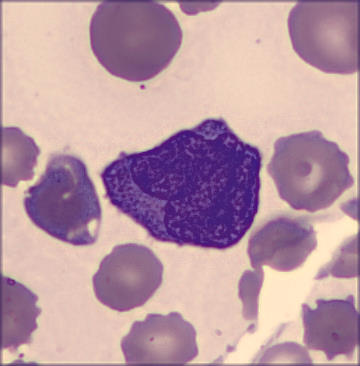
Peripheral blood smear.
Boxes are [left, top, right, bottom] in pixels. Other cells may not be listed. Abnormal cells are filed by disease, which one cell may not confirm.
Acute promyelocytic leukemia (AML-M3) cell: [100, 116, 263, 251]